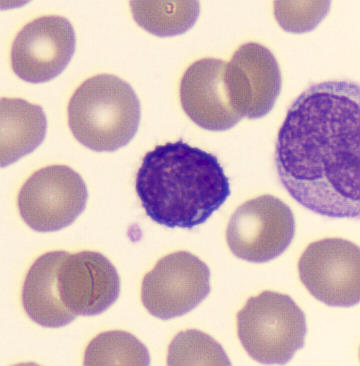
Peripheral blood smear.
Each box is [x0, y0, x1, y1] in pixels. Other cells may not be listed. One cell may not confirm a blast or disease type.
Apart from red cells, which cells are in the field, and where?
Lymphocyte: [132, 137, 231, 232]
Monocyte: [275, 66, 360, 215]